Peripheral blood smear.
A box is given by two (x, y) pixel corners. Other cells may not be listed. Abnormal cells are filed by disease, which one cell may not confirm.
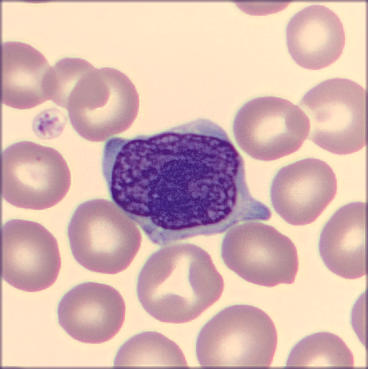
(101, 117)-(262, 244): Sézary cell